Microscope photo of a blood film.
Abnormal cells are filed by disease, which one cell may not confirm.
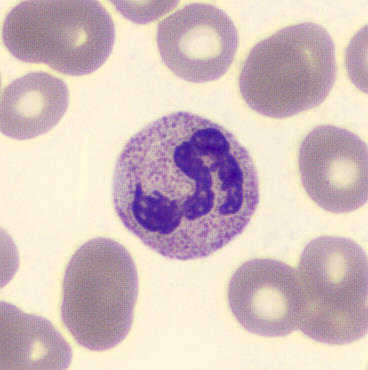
Cell type: neutrophil.